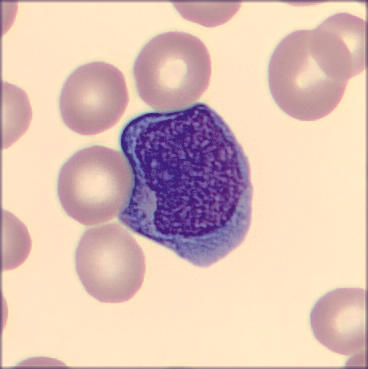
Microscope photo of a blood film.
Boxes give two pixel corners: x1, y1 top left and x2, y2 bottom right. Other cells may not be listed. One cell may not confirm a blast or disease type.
Myeloblast: x1=115 y1=100 x2=254 y2=266